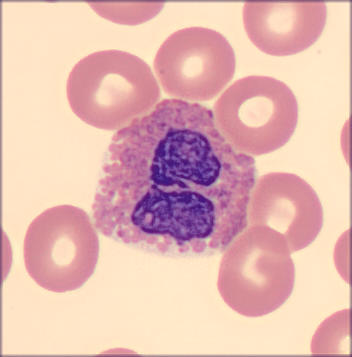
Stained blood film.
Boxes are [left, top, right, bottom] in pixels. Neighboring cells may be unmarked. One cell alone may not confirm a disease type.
Eosinophil: [92, 98, 254, 261]